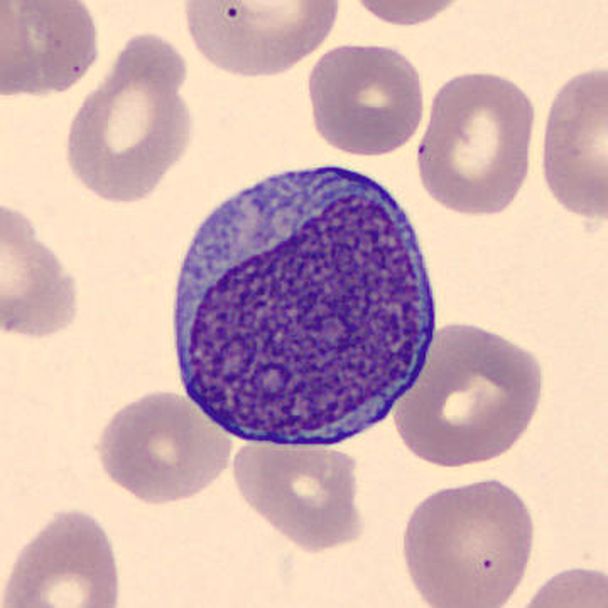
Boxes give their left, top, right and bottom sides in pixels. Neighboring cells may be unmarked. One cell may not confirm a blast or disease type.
Microscope photo of a blood film.
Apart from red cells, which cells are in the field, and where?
Myeloblast: left=171, top=165, right=440, bottom=446